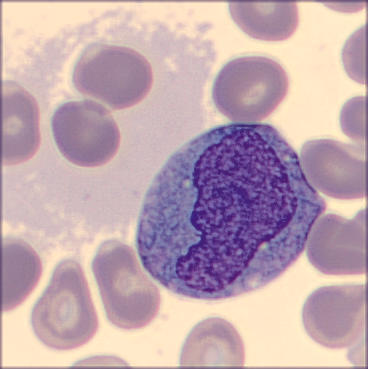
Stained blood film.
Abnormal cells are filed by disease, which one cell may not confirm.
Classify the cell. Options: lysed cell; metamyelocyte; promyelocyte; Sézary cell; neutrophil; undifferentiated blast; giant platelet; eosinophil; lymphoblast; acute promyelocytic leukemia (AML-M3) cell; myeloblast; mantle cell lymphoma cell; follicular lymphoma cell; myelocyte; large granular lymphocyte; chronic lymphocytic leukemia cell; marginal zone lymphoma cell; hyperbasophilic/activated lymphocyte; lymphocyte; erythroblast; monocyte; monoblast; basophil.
Monocyte.